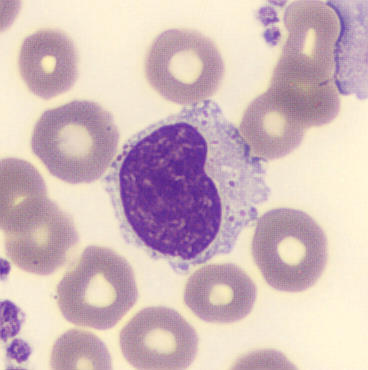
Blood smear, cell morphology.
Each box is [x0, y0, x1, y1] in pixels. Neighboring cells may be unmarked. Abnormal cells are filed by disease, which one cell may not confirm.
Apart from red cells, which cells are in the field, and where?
Large granular lymphocyte: [105, 100, 268, 275]